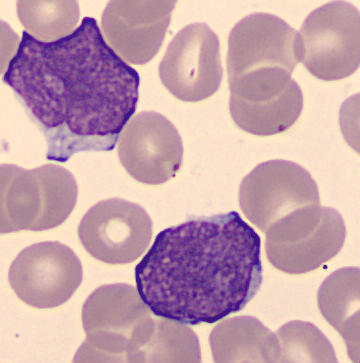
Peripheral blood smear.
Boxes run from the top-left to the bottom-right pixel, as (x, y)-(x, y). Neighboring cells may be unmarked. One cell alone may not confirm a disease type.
(3, 16)-(142, 162): mantle cell lymphoma cell
(134, 208)-(263, 325): mantle cell lymphoma cell